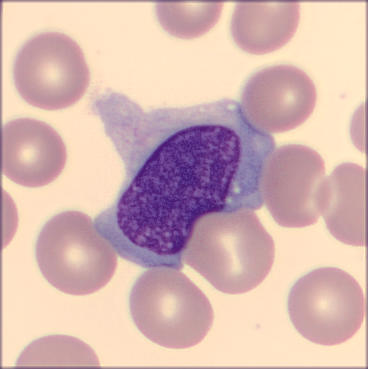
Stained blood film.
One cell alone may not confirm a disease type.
Cell type: hyperbasophilic/activated lymphocyte.